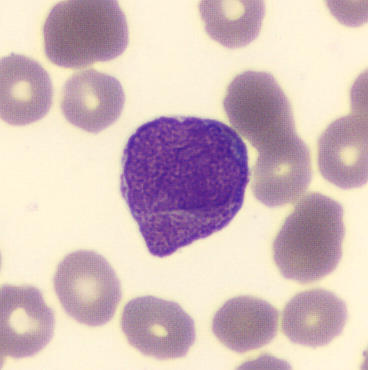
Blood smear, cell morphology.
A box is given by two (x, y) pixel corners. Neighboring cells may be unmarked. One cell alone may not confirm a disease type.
Acute promyelocytic leukemia (AML-M3) cell: (116, 113)-(250, 258)